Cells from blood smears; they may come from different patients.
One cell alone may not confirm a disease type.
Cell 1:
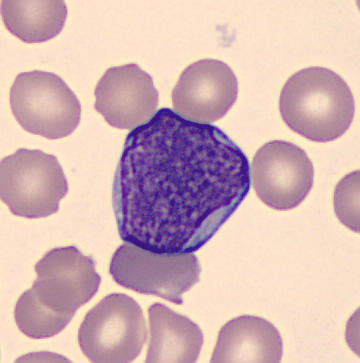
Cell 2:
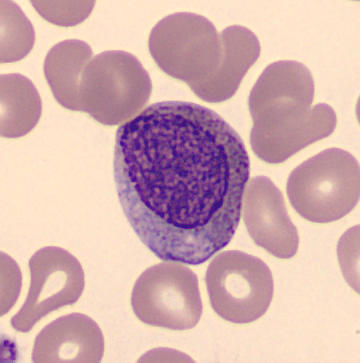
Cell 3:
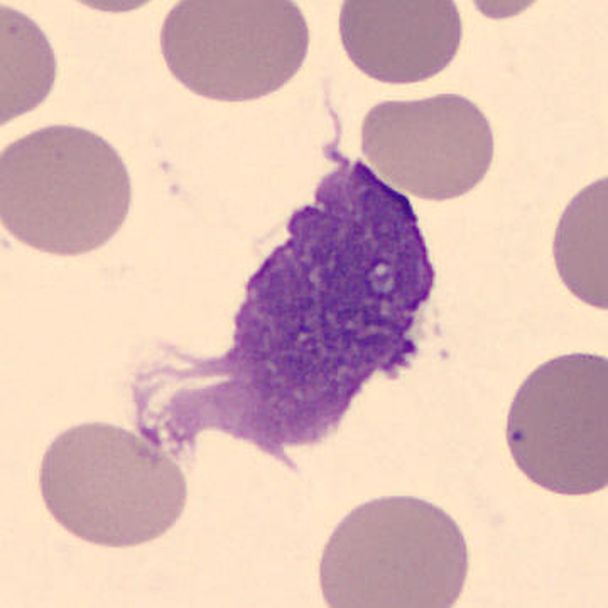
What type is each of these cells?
Cell 1: lymphoblast
Cell 2: myelocyte
Cell 3: lysed cell